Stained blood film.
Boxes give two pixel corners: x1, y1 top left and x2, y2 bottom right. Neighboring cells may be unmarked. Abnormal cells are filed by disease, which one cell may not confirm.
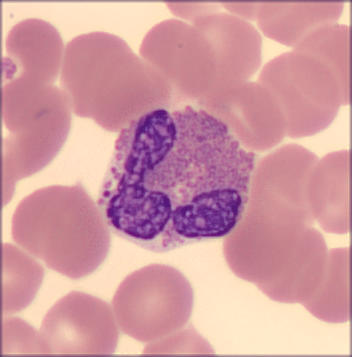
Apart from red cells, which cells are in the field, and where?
Eosinophil: x1=99 y1=101 x2=254 y2=251